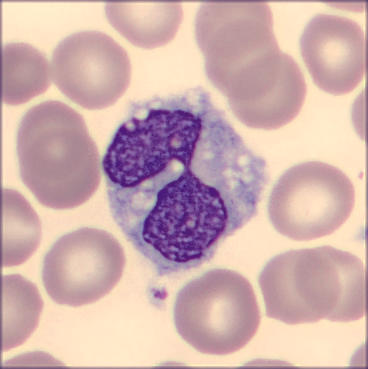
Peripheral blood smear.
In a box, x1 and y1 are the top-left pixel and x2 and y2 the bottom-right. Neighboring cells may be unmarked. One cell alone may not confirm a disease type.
x1=99 y1=85 x2=266 y2=278: monocyte